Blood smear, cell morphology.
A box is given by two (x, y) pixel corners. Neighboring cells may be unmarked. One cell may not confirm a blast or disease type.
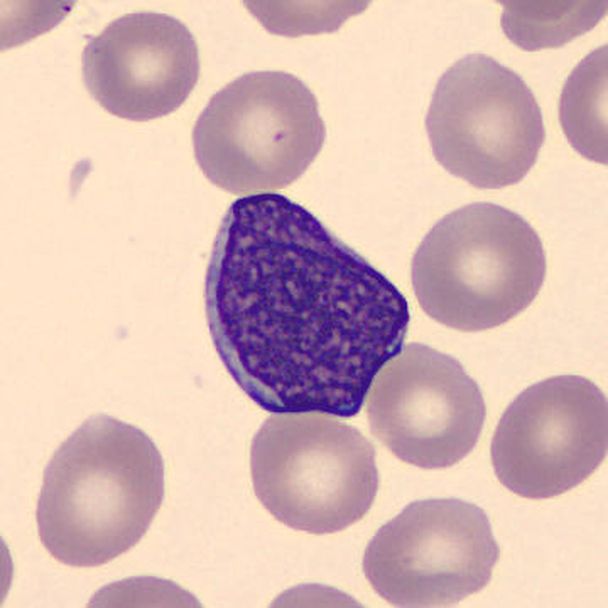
Undifferentiated blast: (201, 192)-(411, 420)